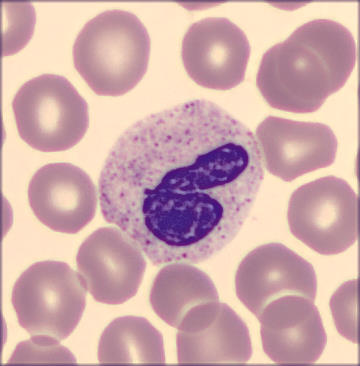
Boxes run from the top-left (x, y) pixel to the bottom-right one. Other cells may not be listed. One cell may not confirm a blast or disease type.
Microscope photo of a blood film.
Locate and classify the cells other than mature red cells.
Neutrophil: (98, 98) to (265, 267)